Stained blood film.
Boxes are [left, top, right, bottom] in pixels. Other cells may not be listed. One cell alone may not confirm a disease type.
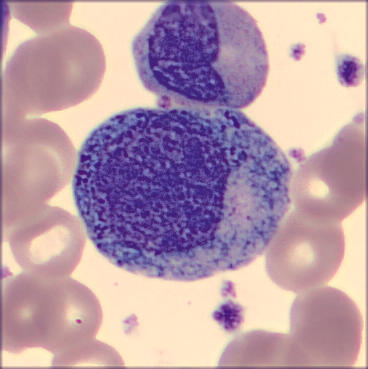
Promyelocyte: [67, 100, 296, 282]
Promyelocyte: [132, 2, 270, 89]